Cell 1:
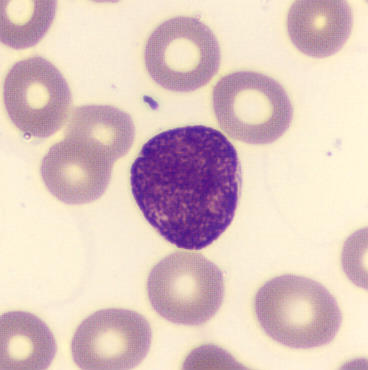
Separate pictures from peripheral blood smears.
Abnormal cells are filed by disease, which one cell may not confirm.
Myeloblast.
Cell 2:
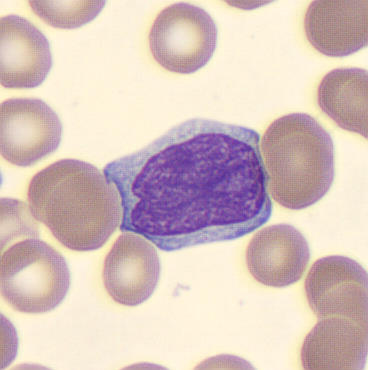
Lymphoblast.